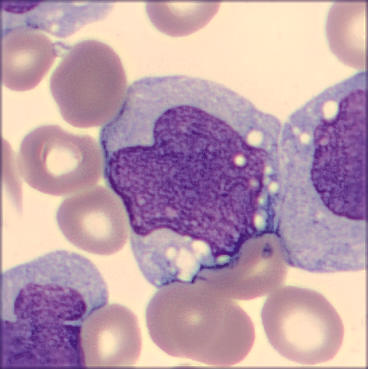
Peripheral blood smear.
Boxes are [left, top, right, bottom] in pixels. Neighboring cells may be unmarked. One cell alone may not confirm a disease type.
3 cells are marked: monoblast (3).
Monoblast: [9, 234, 108, 369]
Monoblast: [100, 71, 282, 296]
Monoblast: [265, 48, 368, 280]